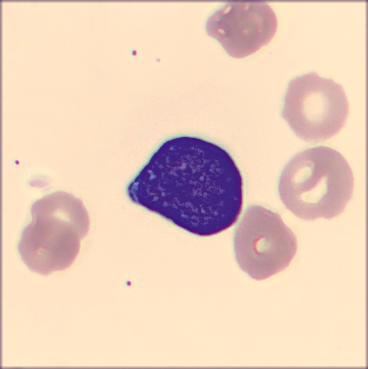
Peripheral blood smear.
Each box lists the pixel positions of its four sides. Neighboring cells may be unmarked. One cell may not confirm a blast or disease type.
left=125, top=133, right=244, bottom=237: lymphoblast